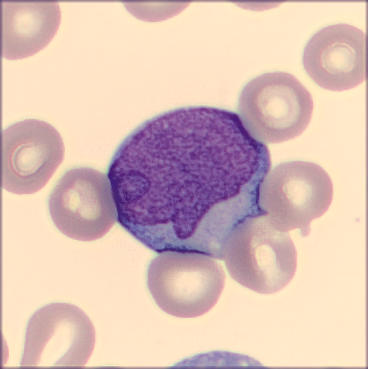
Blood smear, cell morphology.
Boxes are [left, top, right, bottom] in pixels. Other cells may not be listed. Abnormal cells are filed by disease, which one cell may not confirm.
Monoblast: [103, 103, 271, 258]